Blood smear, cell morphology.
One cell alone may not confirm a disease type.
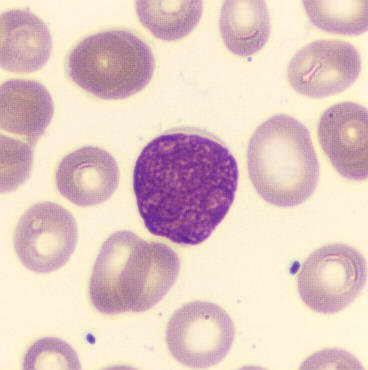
Cell type: lymphoblast.